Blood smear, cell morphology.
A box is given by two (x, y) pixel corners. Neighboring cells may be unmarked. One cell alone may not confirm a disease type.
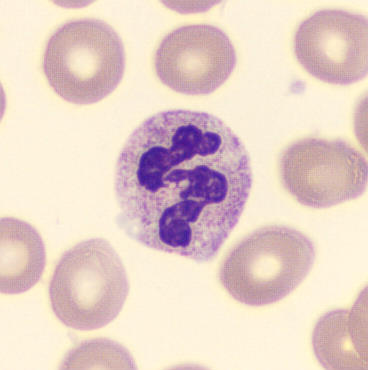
(112, 104)-(253, 262): neutrophil